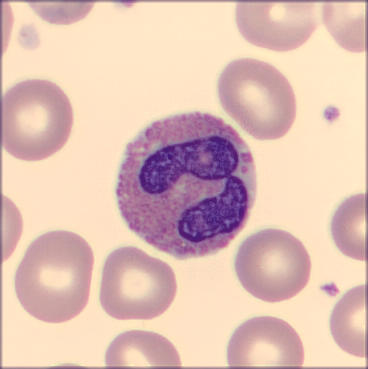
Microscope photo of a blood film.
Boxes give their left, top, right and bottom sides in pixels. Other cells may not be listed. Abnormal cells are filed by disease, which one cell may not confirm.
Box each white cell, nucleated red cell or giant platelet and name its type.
Eosinophil: left=115, top=108, right=257, bottom=260